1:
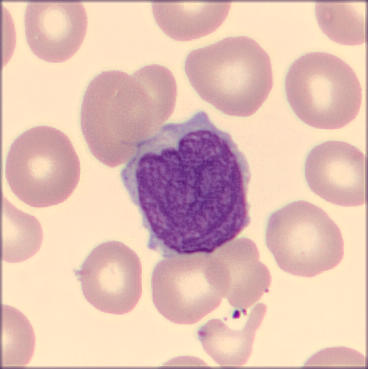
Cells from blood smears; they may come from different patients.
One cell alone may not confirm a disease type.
Sézary cell.
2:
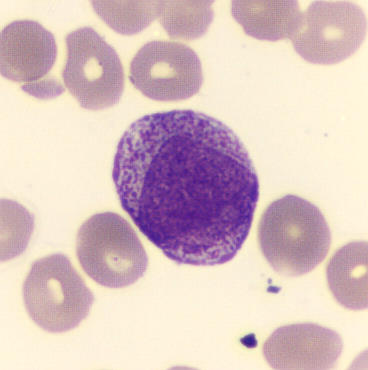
Acute promyelocytic leukemia (AML-M3) cell.